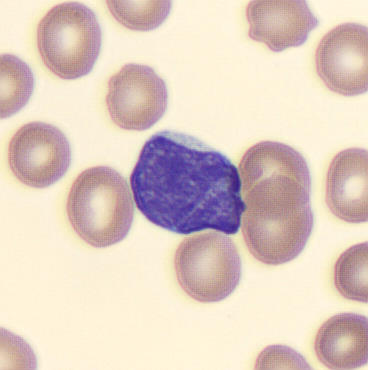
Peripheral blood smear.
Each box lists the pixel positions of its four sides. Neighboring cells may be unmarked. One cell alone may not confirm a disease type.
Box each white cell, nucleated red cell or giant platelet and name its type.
Lymphoblast: left=128, top=124, right=245, bottom=237